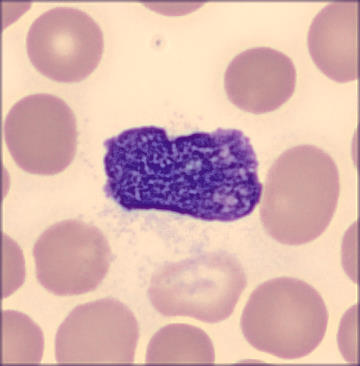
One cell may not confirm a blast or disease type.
Microscope photo of a blood film.
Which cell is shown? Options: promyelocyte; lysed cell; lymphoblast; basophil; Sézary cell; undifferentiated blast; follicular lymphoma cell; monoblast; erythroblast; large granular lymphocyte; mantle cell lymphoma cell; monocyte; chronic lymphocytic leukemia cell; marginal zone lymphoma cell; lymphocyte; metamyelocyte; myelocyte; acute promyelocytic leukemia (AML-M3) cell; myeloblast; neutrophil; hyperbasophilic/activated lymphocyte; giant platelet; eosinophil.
Lysed cell.